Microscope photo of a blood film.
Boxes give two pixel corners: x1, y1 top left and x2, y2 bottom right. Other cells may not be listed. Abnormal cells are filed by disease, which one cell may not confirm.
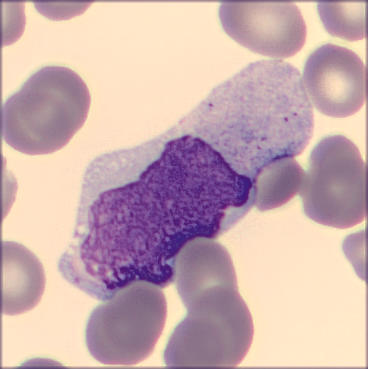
Monocyte: x1=68 y1=63 x2=310 y2=303